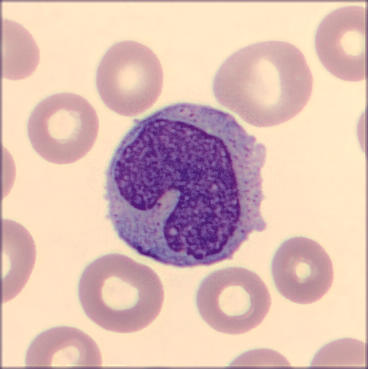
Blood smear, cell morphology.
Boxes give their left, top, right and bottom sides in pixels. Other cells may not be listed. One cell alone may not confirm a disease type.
left=102, top=101, right=266, bottom=270: monocyte